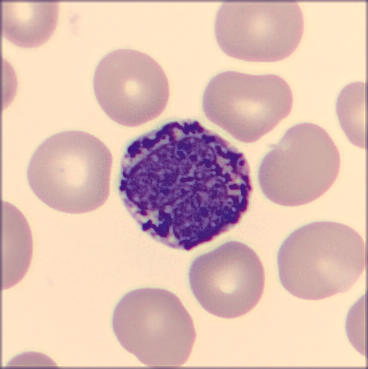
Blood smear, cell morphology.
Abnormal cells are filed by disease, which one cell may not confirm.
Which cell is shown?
Basophil.